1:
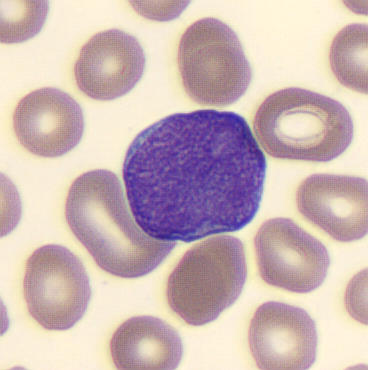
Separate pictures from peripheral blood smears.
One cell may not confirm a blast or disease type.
Myeloblast.
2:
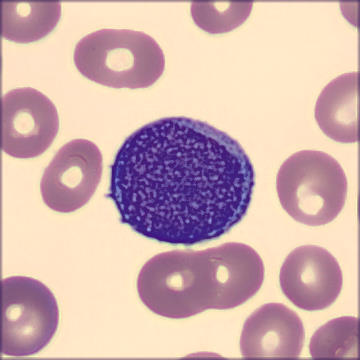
Acute promyelocytic leukemia (AML-M3) cell.